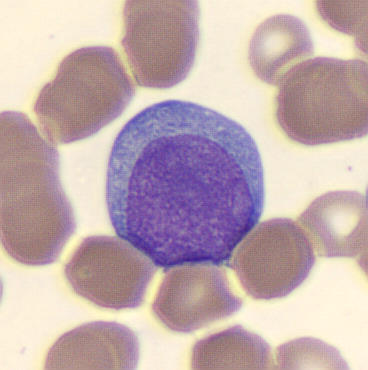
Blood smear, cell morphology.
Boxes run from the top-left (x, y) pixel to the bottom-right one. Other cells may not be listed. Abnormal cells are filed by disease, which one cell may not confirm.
(101, 94) to (270, 273): monoblast